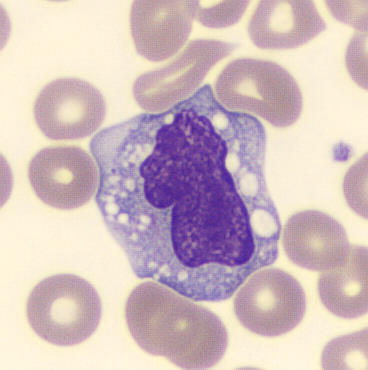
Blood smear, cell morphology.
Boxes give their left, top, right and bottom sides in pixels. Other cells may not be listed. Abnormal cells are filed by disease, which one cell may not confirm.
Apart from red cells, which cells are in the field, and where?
Monocyte: left=89, top=86, right=282, bottom=305